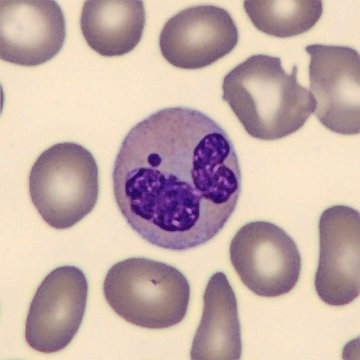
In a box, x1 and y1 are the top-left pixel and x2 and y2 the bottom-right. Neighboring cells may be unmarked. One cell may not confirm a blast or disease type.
Stained blood film.
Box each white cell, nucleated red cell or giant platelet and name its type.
Neutrophil: x1=109 y1=103 x2=245 y2=254